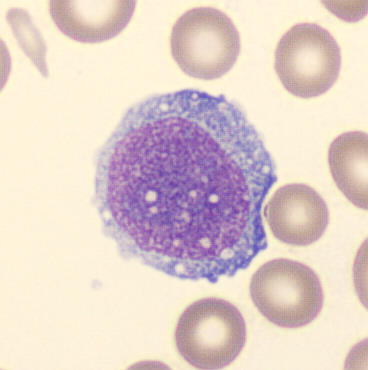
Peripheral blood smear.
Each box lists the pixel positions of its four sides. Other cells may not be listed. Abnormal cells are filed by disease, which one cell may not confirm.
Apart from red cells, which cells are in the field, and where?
Monoblast: left=91, top=80, right=279, bottom=287